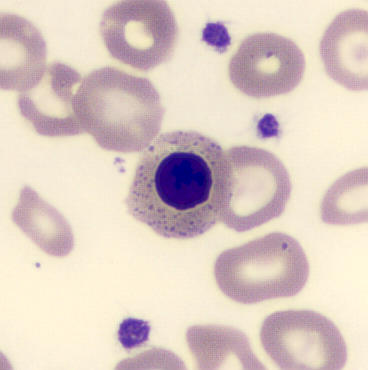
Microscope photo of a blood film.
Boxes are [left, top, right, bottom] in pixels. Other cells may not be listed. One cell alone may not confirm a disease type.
[128, 126, 231, 241]: erythroblast